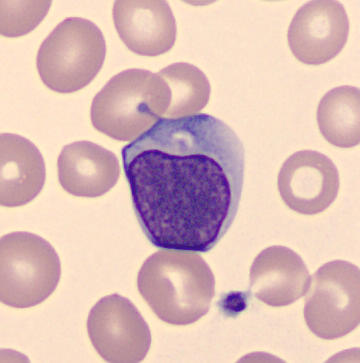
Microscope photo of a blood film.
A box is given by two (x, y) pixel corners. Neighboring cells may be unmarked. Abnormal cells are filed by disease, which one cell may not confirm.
Hyperbasophilic/activated lymphocyte: (120, 112)-(246, 254)